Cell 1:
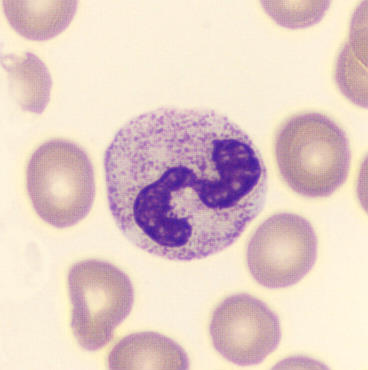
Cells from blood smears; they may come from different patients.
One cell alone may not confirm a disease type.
Neutrophil.
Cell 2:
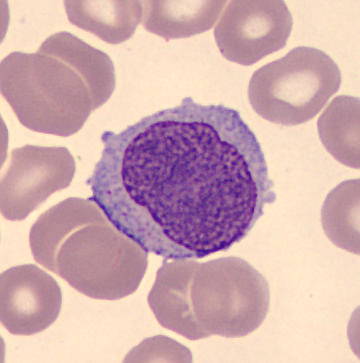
Monoblast.